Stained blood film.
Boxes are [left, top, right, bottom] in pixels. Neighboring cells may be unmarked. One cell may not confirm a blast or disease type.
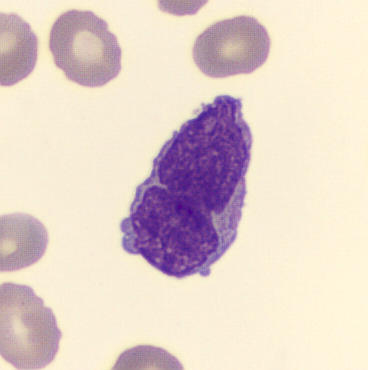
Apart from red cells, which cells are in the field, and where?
Acute promyelocytic leukemia (AML-M3) cell: [117, 92, 258, 279]